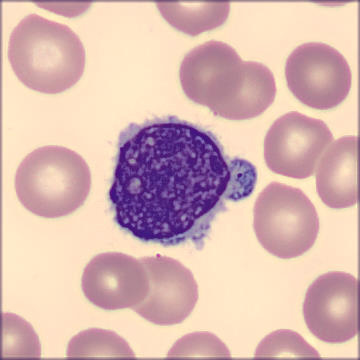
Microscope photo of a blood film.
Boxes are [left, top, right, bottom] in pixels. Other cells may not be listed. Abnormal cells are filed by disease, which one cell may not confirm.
Mantle cell lymphoma cell: [107, 113, 232, 249]